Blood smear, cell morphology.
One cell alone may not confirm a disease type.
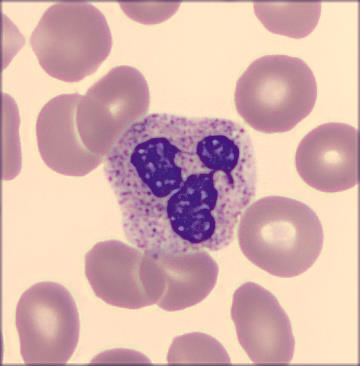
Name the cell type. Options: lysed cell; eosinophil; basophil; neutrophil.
This is a neutrophil.